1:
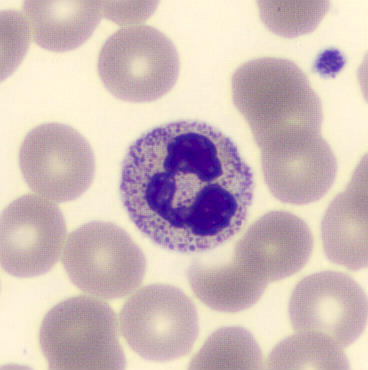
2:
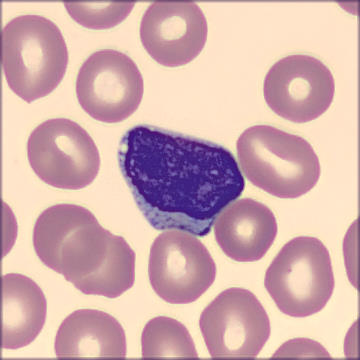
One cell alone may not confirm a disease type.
Cells from blood smears; they may come from different patients.
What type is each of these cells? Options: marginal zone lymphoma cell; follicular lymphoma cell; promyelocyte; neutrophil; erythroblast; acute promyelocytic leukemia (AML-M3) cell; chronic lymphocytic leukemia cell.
1: neutrophil
2: chronic lymphocytic leukemia cell